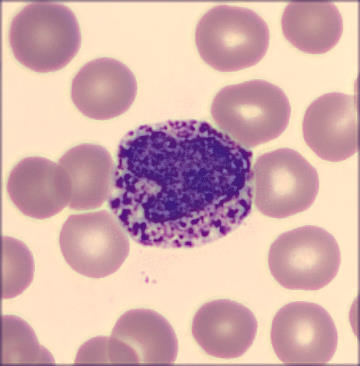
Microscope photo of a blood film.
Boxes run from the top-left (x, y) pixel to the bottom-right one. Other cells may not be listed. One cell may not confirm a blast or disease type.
(106, 116) to (255, 250): basophil